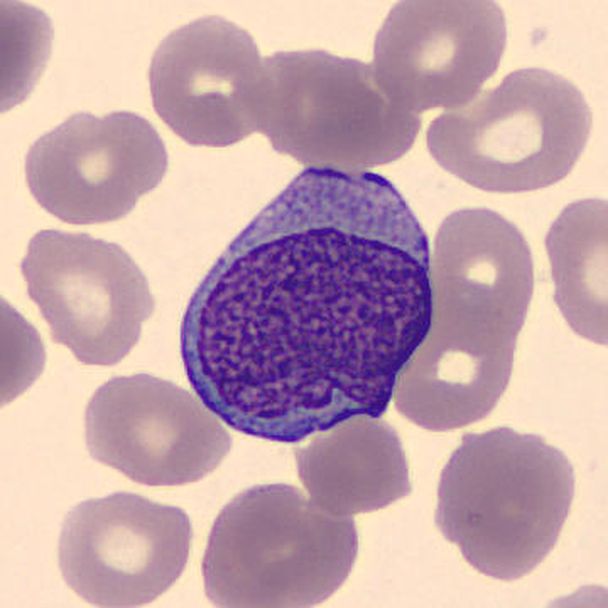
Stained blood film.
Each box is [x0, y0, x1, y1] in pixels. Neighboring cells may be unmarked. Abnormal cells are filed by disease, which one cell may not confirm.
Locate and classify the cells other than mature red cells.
Myeloblast: [180, 166, 434, 444]